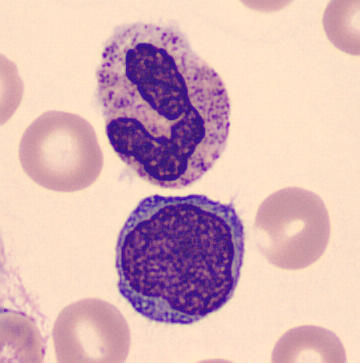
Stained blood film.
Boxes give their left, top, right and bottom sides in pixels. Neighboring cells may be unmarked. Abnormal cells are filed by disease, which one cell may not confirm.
Neutrophil: left=93, top=20, right=232, bottom=192
Marginal zone lymphoma cell: left=111, top=192, right=246, bottom=326